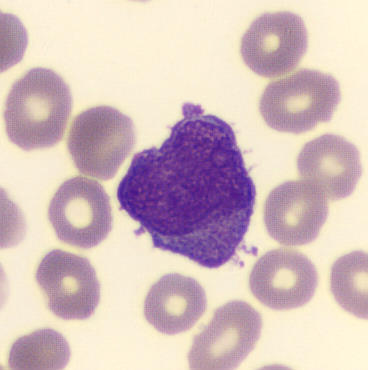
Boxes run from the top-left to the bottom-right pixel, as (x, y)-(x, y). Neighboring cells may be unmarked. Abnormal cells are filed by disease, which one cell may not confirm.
Stained blood film.
(116, 103)-(259, 269): acute promyelocytic leukemia (AML-M3) cell